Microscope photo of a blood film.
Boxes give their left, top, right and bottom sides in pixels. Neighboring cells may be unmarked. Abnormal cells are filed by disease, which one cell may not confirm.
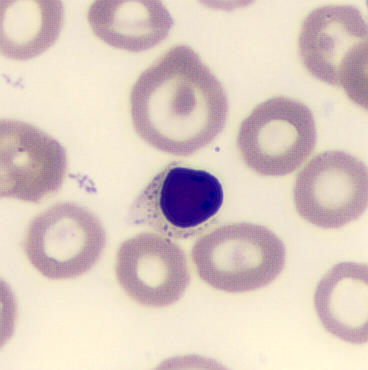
left=133, top=161, right=224, bottom=233: erythroblast